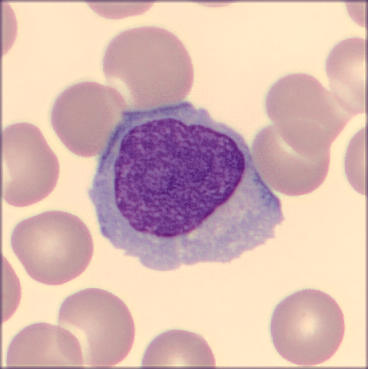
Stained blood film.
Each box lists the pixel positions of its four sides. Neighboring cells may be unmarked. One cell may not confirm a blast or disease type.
left=86, top=98, right=282, bottom=272: marginal zone lymphoma cell